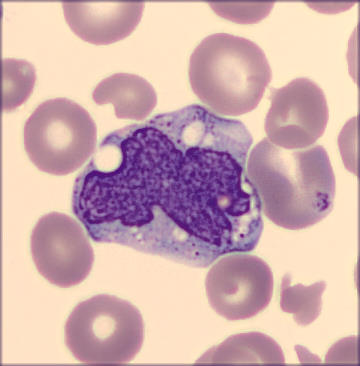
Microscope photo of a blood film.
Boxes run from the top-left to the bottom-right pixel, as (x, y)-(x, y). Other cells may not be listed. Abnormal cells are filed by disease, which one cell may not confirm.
(69, 102)-(263, 269): monocyte